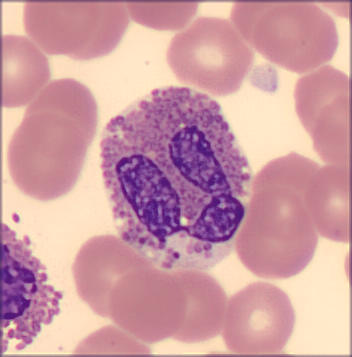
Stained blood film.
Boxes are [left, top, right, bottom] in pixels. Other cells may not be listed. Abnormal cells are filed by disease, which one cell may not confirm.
[0, 217, 59, 354]: eosinophil
[96, 83, 250, 275]: eosinophil